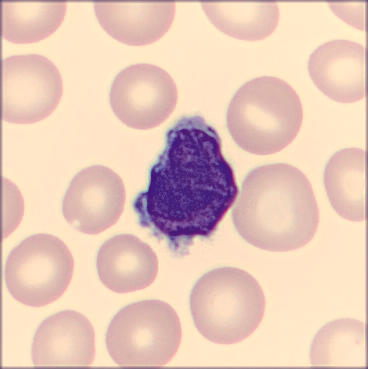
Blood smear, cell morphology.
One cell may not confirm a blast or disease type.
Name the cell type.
The cell is a Sézary cell.